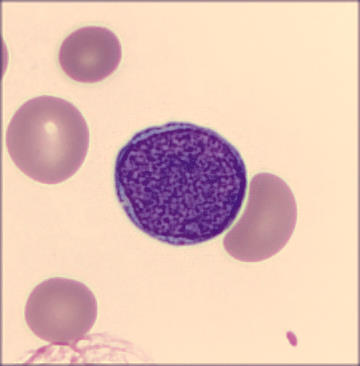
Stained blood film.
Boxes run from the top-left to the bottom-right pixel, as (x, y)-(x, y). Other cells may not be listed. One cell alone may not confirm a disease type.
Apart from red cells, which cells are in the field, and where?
Lymphoblast: (112, 119)-(247, 247)